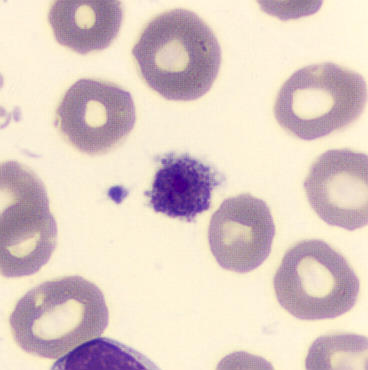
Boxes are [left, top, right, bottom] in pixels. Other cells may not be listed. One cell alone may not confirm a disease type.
Microscope photo of a blood film.
[144, 152, 222, 221]: giant platelet